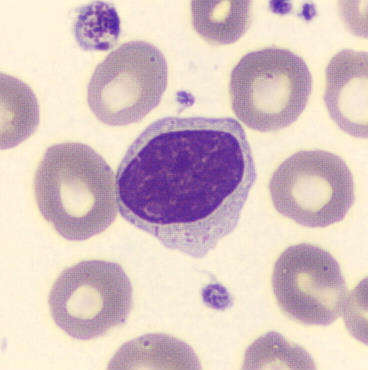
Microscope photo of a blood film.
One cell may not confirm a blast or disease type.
Lymphocyte.